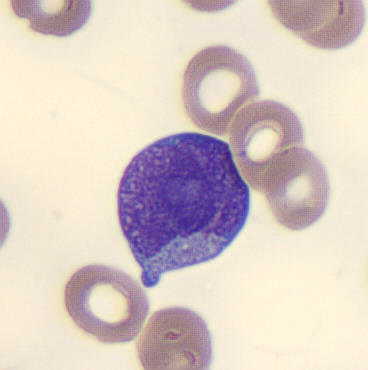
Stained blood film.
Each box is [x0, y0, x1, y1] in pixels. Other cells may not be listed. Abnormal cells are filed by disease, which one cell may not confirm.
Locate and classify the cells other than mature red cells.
Myeloblast: [109, 128, 254, 288]